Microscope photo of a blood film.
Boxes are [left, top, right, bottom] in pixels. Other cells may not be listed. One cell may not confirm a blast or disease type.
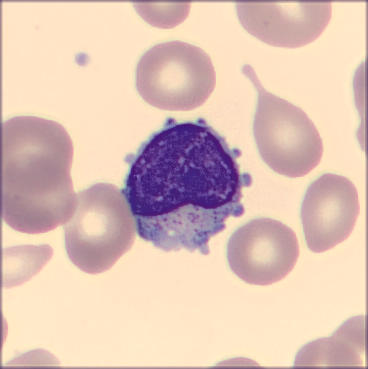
Large granular lymphocyte: [120, 117, 244, 256]